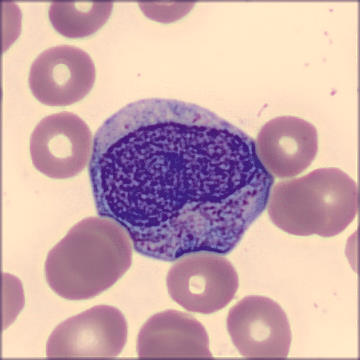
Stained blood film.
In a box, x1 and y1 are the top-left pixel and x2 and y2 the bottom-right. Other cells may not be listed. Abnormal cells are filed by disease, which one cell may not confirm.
Acute promyelocytic leukemia (AML-M3) cell: x1=87 y1=94 x2=269 y2=264